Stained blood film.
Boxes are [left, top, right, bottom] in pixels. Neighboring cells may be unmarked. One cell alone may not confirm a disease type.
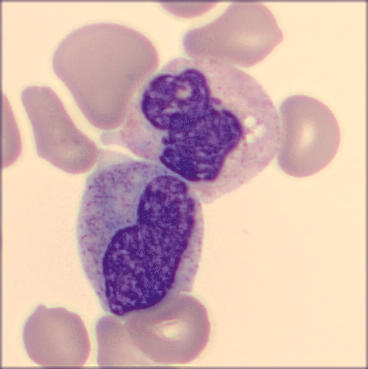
[52, 162, 226, 324]: monocyte
[122, 54, 279, 203]: neutrophil